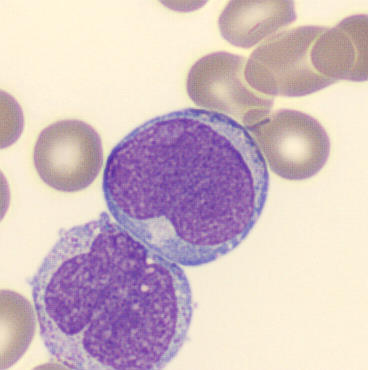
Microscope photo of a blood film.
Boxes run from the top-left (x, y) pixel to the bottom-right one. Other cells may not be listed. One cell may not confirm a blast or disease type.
Monocyte: (28, 220) to (144, 370)
Monoblast: (98, 105) to (273, 269)